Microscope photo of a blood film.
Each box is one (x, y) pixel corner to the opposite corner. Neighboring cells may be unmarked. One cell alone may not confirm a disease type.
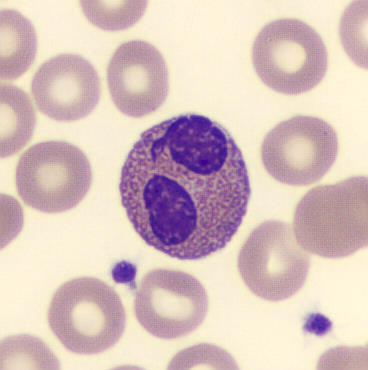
(116, 111) to (254, 262): eosinophil